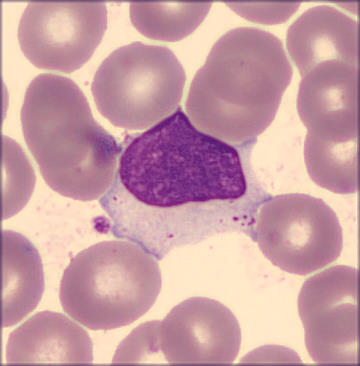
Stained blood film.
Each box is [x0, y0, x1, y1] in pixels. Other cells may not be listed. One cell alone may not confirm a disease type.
Large granular lymphocyte: [98, 109, 263, 259]